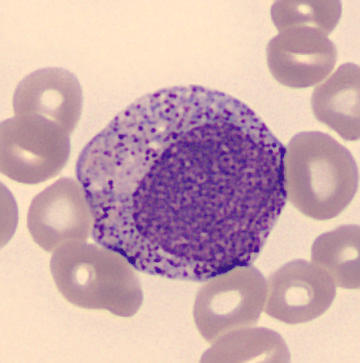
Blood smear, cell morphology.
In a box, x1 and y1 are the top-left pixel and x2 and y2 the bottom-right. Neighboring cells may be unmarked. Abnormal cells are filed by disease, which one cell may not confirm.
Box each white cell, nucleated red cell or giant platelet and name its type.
Promyelocyte: x1=78 y1=81 x2=286 y2=284